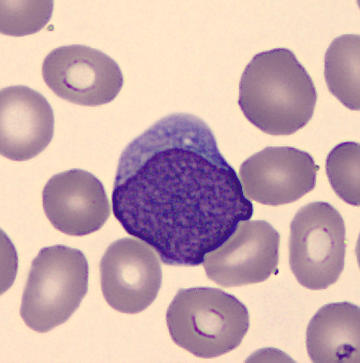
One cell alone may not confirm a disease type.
Microscope photo of a blood film.
Cell type: myeloblast.